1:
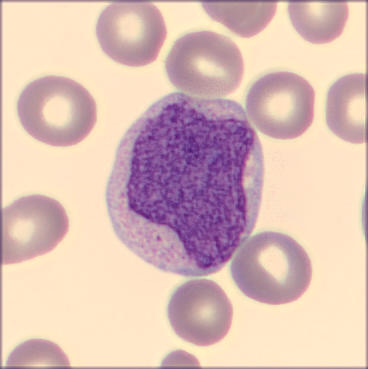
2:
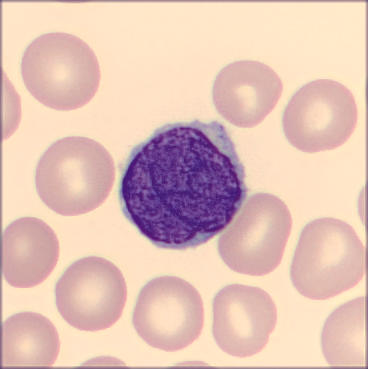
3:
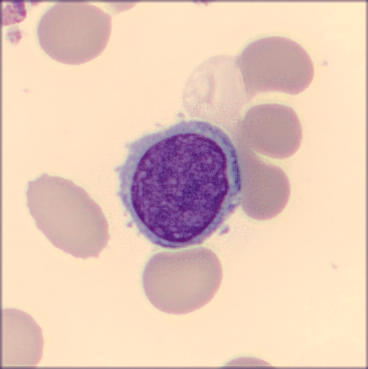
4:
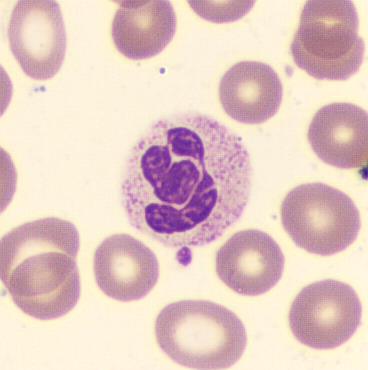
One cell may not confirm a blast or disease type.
Stained blood films; one typed cell per picture, not always from one patient.
1: acute promyelocytic leukemia (AML-M3) cell
2: Sézary cell
3: marginal zone lymphoma cell
4: neutrophil